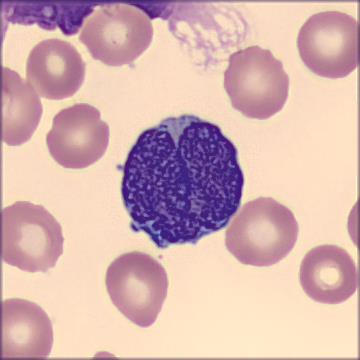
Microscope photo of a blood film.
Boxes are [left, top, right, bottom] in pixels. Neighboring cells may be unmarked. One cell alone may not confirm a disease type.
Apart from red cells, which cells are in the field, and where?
Acute promyelocytic leukemia (AML-M3) cell: [119, 111, 246, 250]